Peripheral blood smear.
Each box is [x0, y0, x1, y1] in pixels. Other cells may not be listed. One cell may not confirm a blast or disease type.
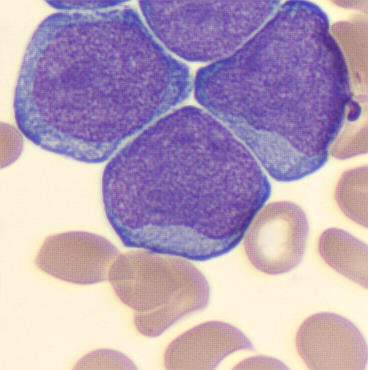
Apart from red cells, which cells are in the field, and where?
Myeloblast: [22, 0, 145, 152]
Myeloblast: [98, 105, 274, 265]
Myeloblast: [179, 0, 327, 169]
3 cells are marked: myeloblast (3).